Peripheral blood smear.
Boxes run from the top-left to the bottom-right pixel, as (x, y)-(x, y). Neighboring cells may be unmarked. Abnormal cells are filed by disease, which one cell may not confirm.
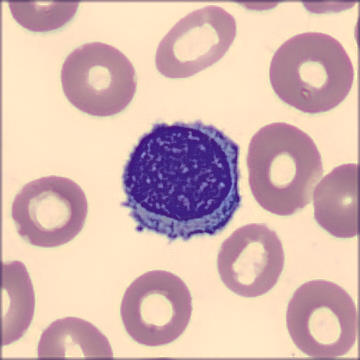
Mantle cell lymphoma cell: (120, 118)-(243, 242)